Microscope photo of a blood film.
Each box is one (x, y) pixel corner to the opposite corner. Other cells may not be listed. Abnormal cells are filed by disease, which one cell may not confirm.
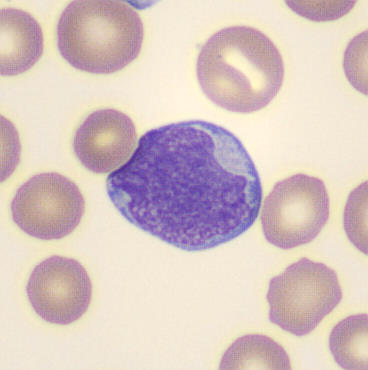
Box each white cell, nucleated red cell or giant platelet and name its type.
Undifferentiated blast: (104, 117) to (266, 254)